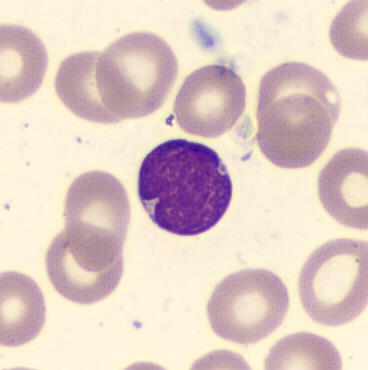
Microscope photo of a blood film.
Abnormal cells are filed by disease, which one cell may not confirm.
Cell type: mantle cell lymphoma cell.